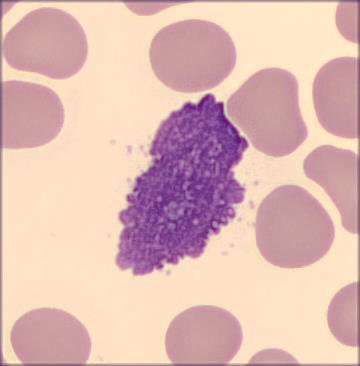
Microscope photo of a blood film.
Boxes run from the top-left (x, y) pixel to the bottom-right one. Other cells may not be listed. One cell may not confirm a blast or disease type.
Lysed cell: (114, 98) to (247, 277)